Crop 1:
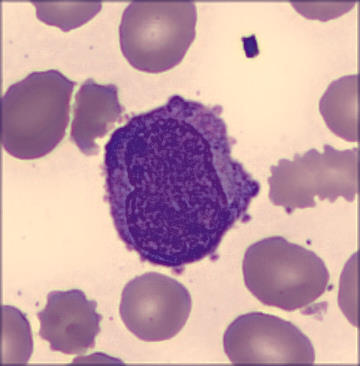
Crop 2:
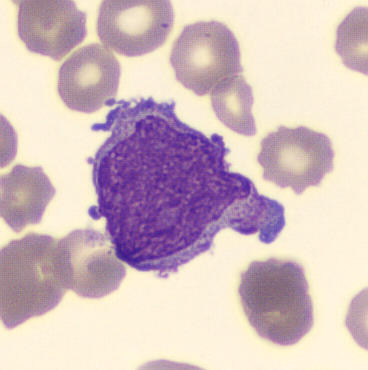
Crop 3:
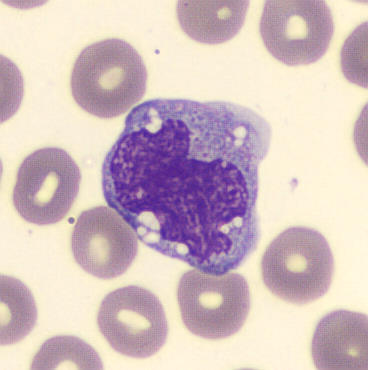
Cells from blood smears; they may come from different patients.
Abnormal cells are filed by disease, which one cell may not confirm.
Crop 1: acute promyelocytic leukemia (AML-M3) cell
Crop 2: acute promyelocytic leukemia (AML-M3) cell
Crop 3: monocyte